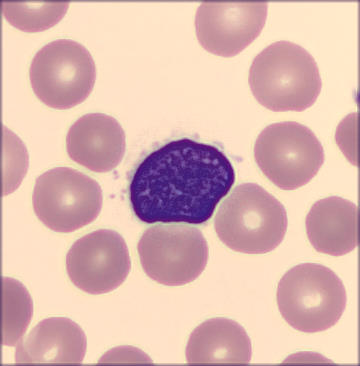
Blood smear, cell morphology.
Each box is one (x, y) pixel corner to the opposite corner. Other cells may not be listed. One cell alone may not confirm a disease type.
Lysed cell: (125, 133) to (235, 223)